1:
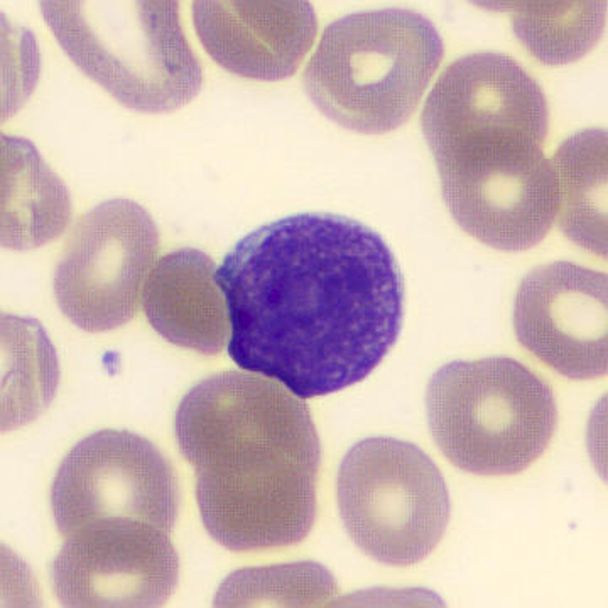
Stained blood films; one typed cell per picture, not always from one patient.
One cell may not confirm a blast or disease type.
Undifferentiated blast.
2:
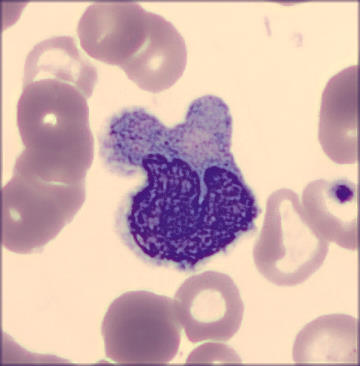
Monocyte.